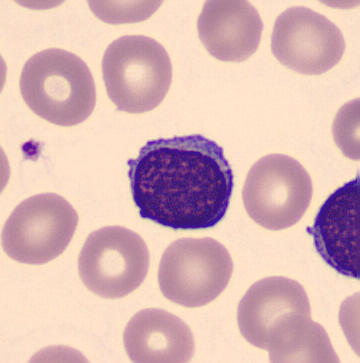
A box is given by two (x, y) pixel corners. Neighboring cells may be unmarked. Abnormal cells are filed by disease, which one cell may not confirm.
Stained blood film.
Chronic lymphocytic leukemia cell: (126, 132)-(235, 231)